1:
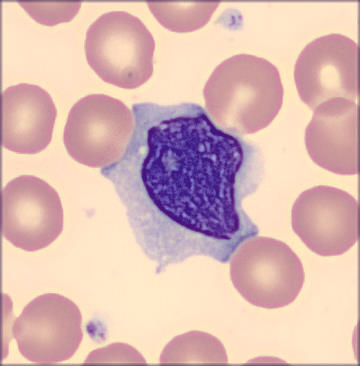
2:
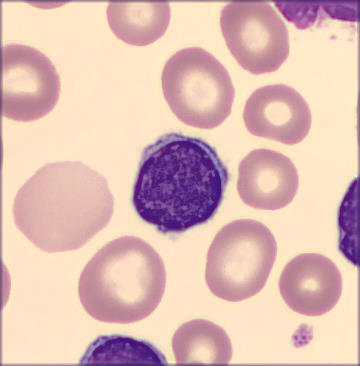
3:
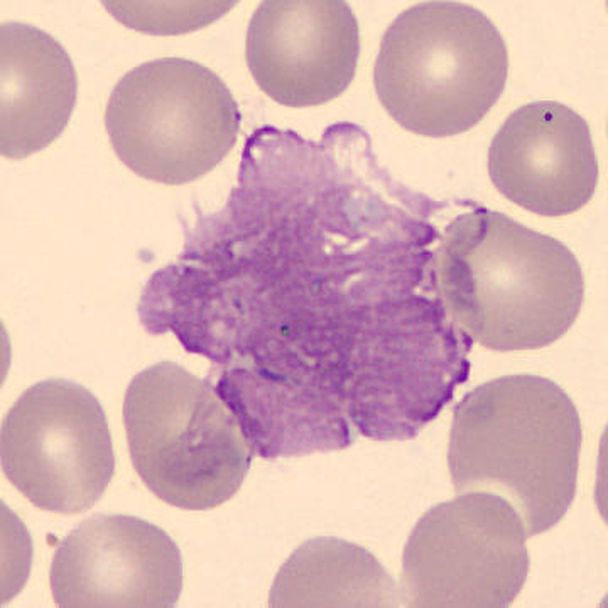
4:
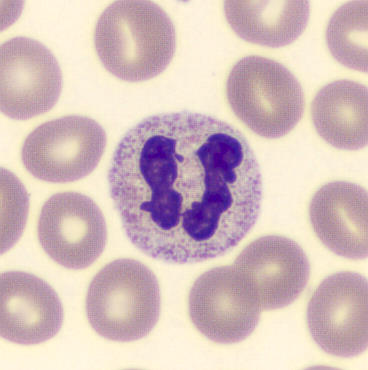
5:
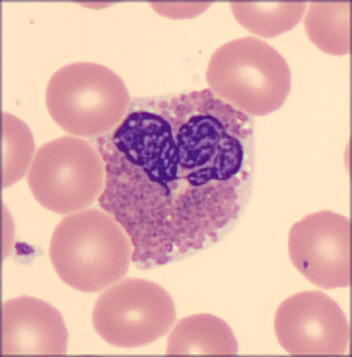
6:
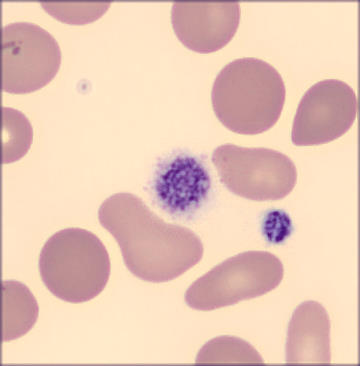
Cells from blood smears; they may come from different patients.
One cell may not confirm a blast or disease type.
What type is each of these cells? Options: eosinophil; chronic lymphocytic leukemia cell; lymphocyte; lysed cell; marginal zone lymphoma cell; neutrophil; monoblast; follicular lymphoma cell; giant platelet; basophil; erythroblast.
1: marginal zone lymphoma cell
2: chronic lymphocytic leukemia cell
3: lysed cell
4: neutrophil
5: eosinophil
6: giant platelet